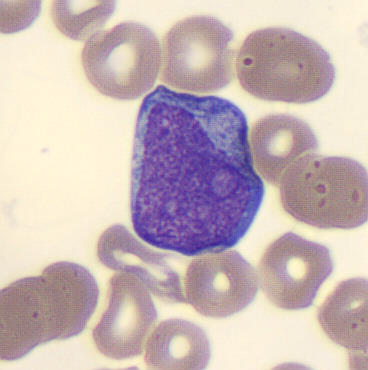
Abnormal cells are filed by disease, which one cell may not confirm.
Peripheral blood smear.
Cell type: myeloblast.